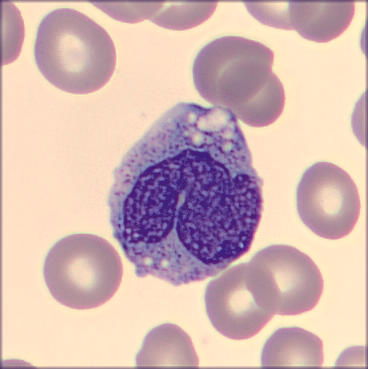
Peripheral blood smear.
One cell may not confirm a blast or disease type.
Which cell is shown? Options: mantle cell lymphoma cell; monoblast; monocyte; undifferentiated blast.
Monocyte.